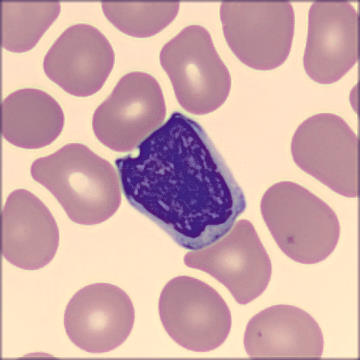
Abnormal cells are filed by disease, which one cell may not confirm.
Blood smear, cell morphology.
Chronic lymphocytic leukemia cell.